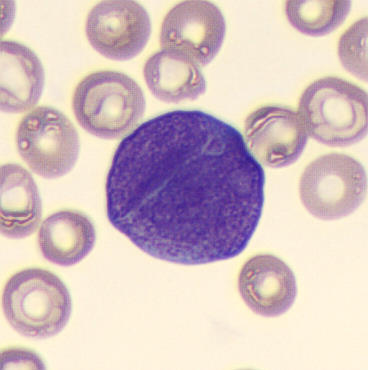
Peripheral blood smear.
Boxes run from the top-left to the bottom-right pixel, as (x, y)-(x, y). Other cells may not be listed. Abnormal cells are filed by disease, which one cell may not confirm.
(99, 105)-(269, 269): acute promyelocytic leukemia (AML-M3) cell